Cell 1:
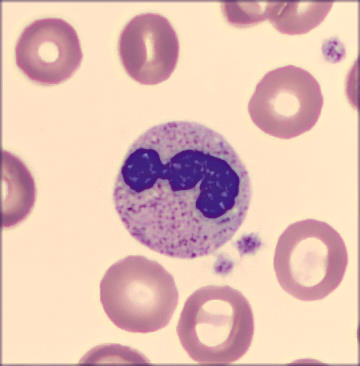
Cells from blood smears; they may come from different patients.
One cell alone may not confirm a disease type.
Neutrophil.
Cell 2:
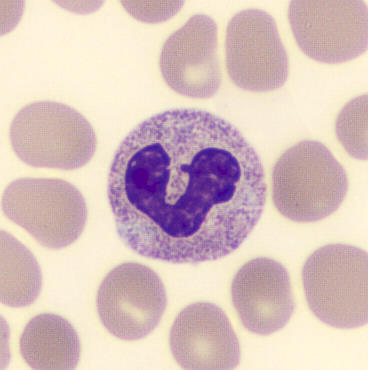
Neutrophil.
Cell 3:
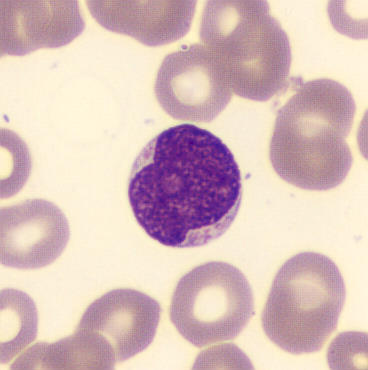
Myeloblast.